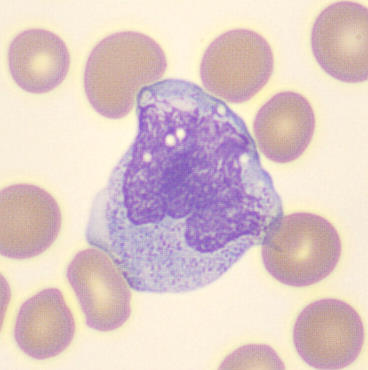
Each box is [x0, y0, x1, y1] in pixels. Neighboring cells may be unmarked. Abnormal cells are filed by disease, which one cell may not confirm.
Stained blood film.
[94, 75, 283, 297]: monocyte